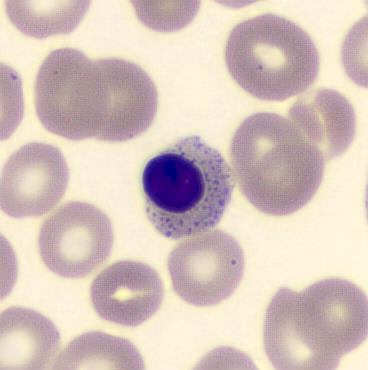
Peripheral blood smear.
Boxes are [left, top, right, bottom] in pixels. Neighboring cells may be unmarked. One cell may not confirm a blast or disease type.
Erythroblast: [140, 134, 232, 239]